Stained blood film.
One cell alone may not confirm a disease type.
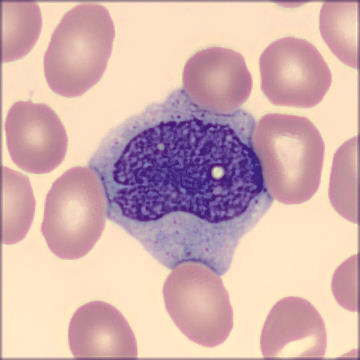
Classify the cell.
This is a monocyte.